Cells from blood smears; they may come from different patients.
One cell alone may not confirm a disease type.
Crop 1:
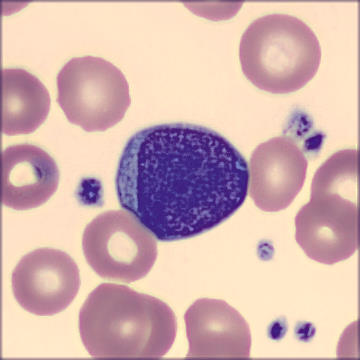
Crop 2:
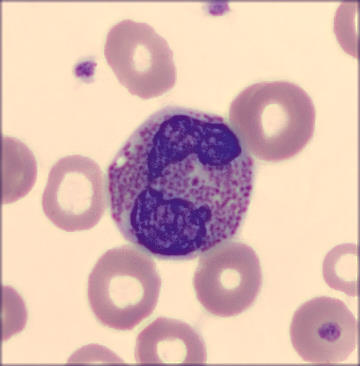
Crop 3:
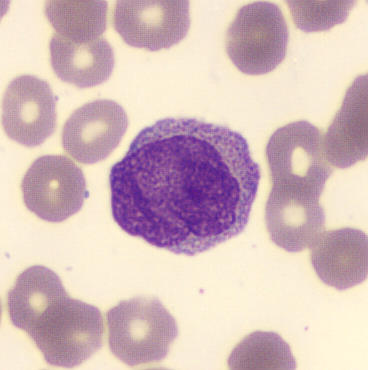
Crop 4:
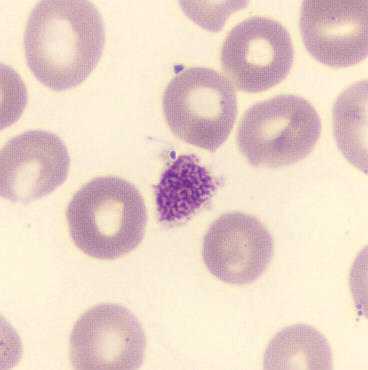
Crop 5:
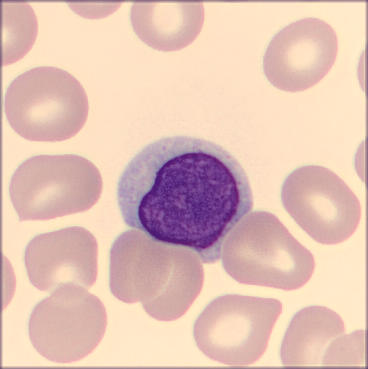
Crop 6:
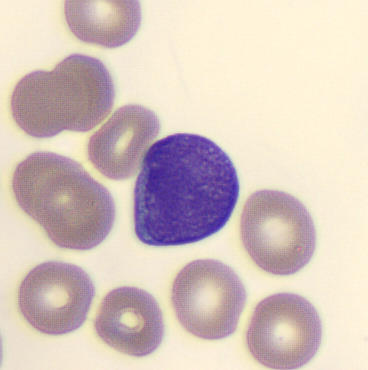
Crop 1: undifferentiated blast
Crop 2: eosinophil
Crop 3: acute promyelocytic leukemia (AML-M3) cell
Crop 4: giant platelet
Crop 5: lymphocyte
Crop 6: undifferentiated blast